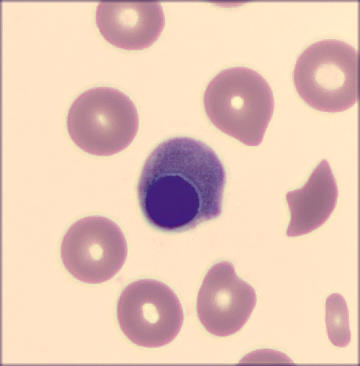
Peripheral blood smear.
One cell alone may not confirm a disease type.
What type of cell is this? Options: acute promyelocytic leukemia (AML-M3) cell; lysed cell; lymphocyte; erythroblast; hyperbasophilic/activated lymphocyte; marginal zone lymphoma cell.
This is an erythroblast.